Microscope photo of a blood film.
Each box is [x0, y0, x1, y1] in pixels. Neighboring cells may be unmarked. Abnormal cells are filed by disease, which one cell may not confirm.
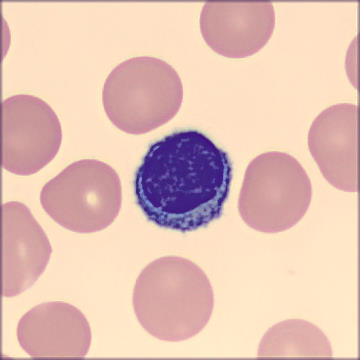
Chronic lymphocytic leukemia cell: [132, 127, 234, 234]